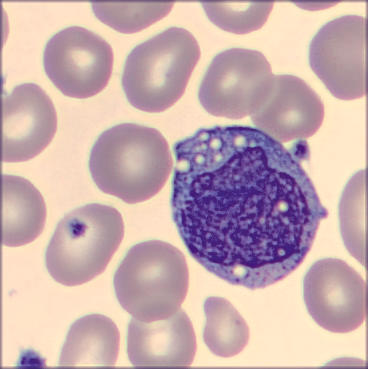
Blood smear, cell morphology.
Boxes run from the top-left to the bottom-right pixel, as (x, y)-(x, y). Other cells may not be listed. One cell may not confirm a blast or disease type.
Monocyte: (166, 123)-(328, 290)